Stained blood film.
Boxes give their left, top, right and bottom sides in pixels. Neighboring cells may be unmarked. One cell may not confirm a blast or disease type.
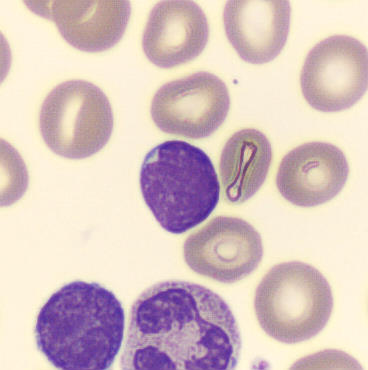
Follicular lymphoma cell: left=30, top=278, right=110, bottom=370
Follicular lymphoma cell: left=136, top=137, right=220, bottom=235